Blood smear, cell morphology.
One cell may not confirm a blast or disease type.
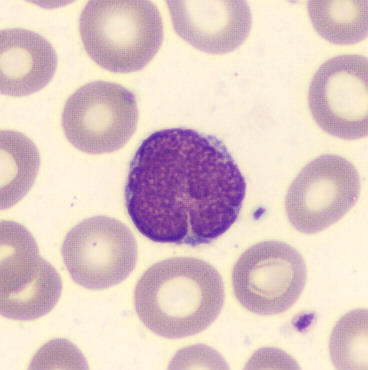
Classified as a mantle cell lymphoma cell.